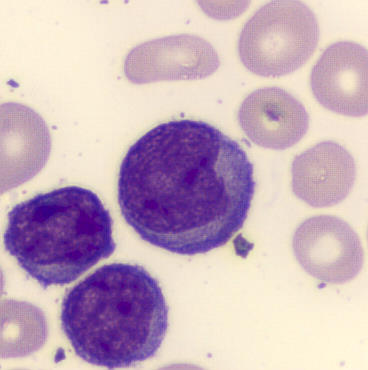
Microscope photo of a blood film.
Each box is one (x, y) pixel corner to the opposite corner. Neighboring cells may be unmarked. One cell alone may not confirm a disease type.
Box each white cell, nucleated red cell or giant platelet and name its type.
3 cells are marked: lymphoblast (3).
Lymphoblast: (2, 180) to (116, 288)
Lymphoblast: (58, 261) to (171, 369)
Lymphoblast: (115, 117) to (259, 260)